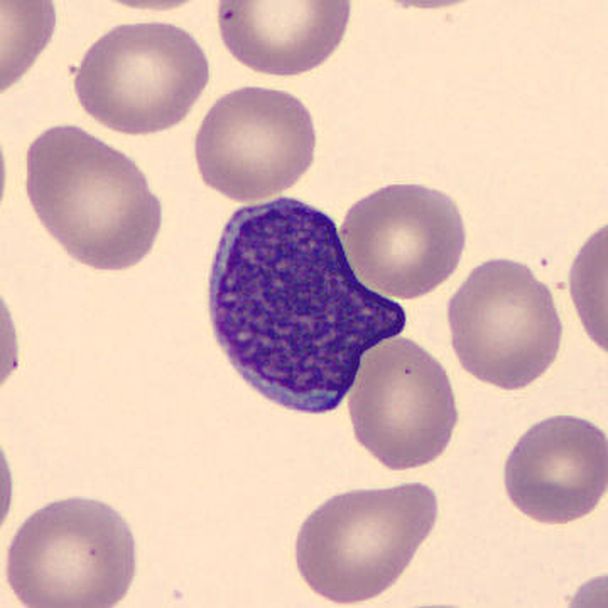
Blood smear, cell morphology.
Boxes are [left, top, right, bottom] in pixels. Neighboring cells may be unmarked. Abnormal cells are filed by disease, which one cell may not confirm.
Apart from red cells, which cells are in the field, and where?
Undifferentiated blast: [205, 200, 404, 418]